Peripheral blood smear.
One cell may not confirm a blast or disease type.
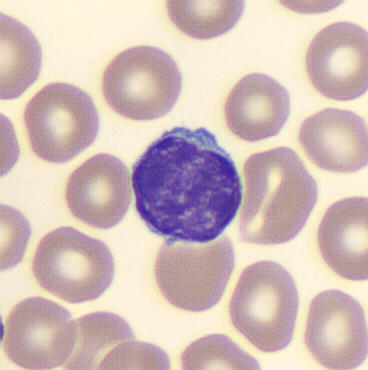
Chronic lymphocytic leukemia cell.